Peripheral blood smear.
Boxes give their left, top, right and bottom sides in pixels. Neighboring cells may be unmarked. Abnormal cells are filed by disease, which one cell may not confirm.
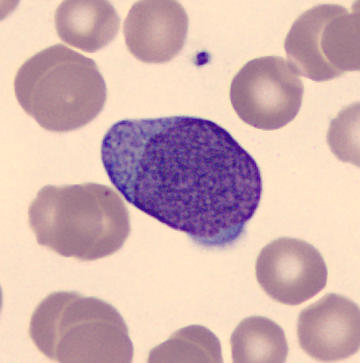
left=98, top=112, right=264, bottom=252: myeloblast